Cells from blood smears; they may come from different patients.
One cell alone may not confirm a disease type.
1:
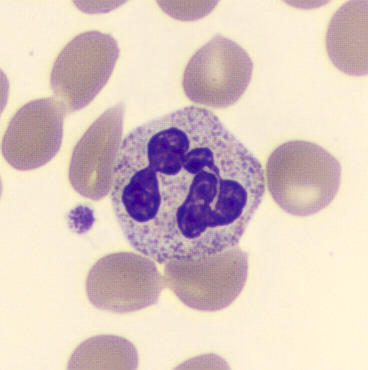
Neutrophil.
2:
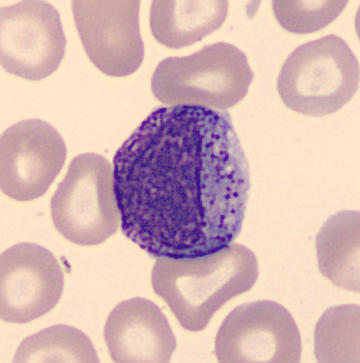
Promyelocyte.
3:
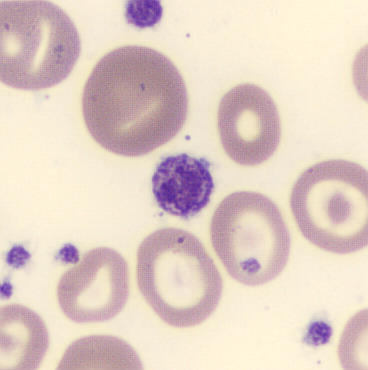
Giant platelet.
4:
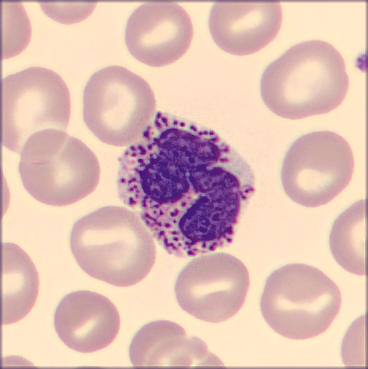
Basophil.
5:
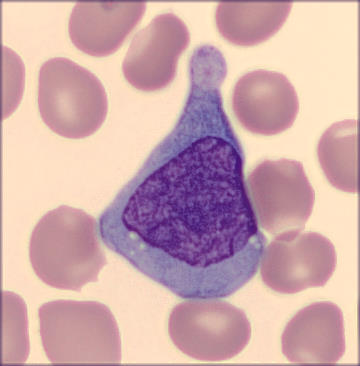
Hyperbasophilic/activated lymphocyte.
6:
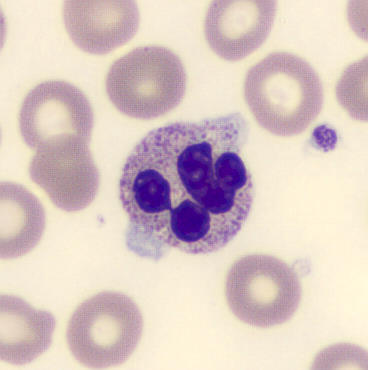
Neutrophil.